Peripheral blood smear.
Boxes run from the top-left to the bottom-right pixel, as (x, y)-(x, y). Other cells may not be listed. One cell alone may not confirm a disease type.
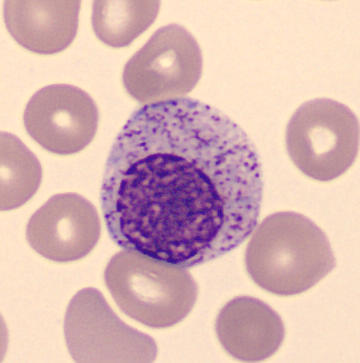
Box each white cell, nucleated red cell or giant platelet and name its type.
Myelocyte: (97, 95)-(264, 270)